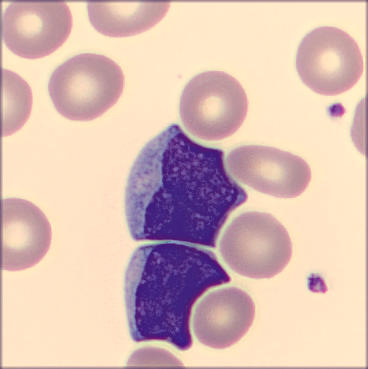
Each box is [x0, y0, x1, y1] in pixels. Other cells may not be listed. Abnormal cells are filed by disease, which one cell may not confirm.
Peripheral blood smear.
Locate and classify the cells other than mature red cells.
Chronic lymphocytic leukemia cell: [123, 240, 229, 348]
Chronic lymphocytic leukemia cell: [124, 122, 244, 247]